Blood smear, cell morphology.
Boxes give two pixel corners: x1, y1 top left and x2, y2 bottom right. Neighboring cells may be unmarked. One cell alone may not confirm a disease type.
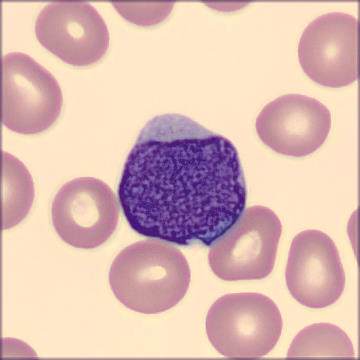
x1=117 y1=113 x2=249 y2=249: undifferentiated blast